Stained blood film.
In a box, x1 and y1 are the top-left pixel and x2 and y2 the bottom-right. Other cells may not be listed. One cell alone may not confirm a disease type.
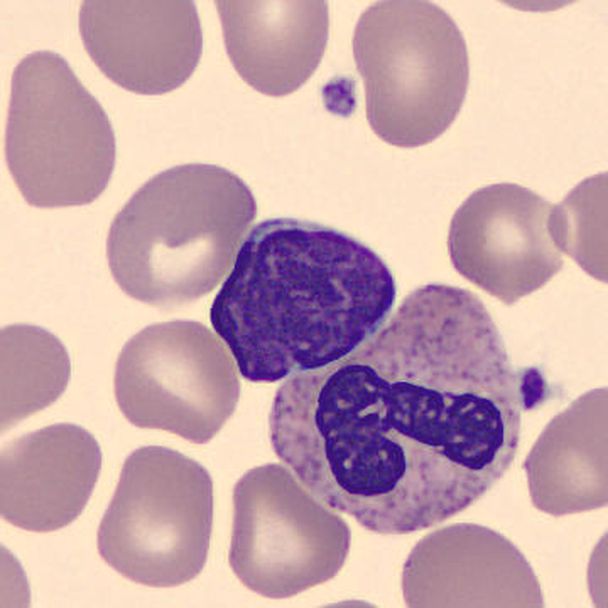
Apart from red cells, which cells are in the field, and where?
Chronic lymphocytic leukemia cell: x1=210 y1=213 x2=399 y2=384
Neutrophil: x1=269 y1=284 x2=522 y2=538